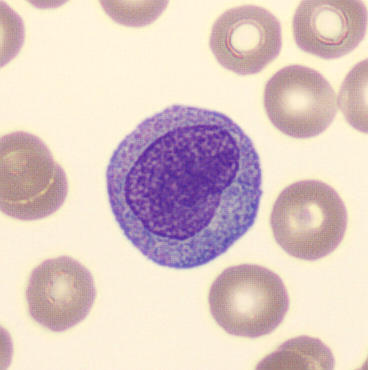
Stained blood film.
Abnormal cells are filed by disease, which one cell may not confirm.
Cell type: monoblast.